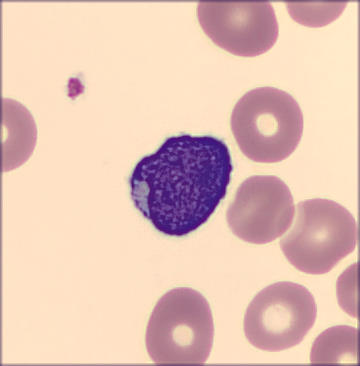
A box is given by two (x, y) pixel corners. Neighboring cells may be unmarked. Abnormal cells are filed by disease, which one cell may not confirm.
Stained blood film.
Lymphoblast: (127, 131)-(233, 237)